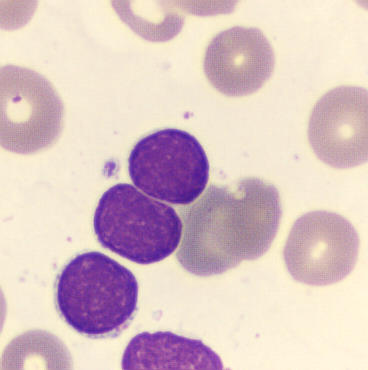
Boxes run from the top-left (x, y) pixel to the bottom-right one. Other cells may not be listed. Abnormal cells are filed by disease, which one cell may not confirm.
Microscope photo of a blood film.
3 cells are marked: follicular lymphoma cell (3).
(52, 248) to (139, 340): follicular lymphoma cell
(90, 182) to (181, 265): follicular lymphoma cell
(125, 126) to (212, 203): follicular lymphoma cell